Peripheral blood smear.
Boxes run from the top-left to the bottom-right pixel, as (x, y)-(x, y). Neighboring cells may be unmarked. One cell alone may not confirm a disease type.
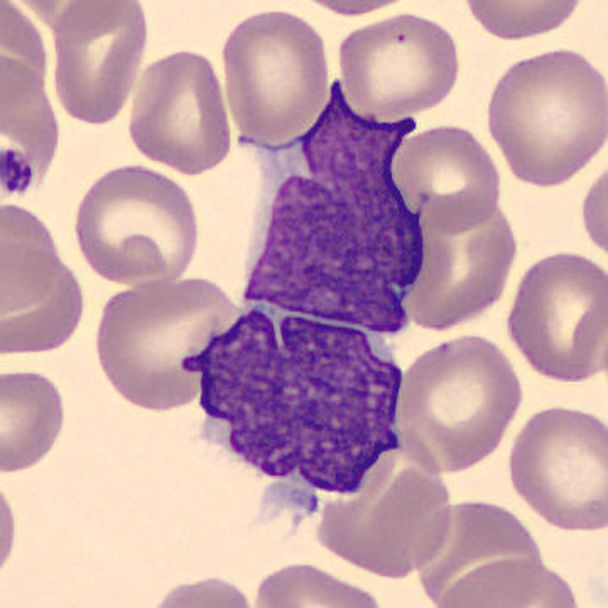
(194, 298)-(404, 500): follicular lymphoma cell
(245, 90)-(425, 337): follicular lymphoma cell